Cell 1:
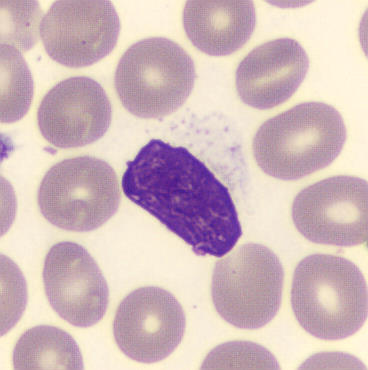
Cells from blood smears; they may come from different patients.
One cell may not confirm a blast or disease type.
Lysed cell.
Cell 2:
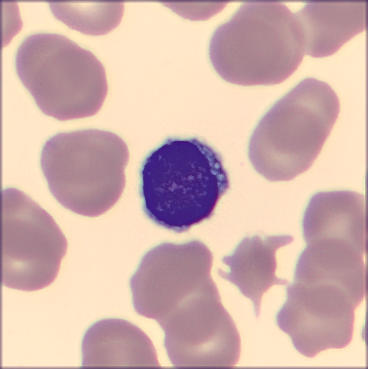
Lymphocyte.
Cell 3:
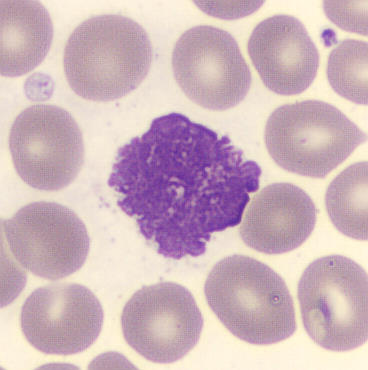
Lysed cell.
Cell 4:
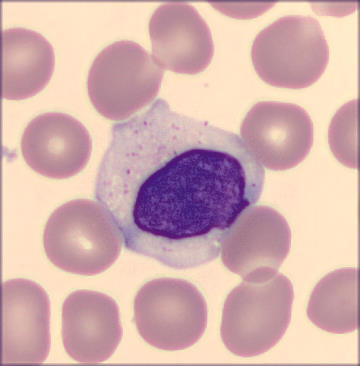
Large granular lymphocyte.
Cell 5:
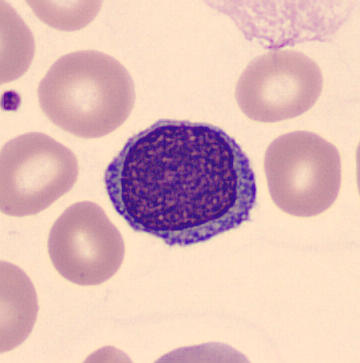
Marginal zone lymphoma cell.
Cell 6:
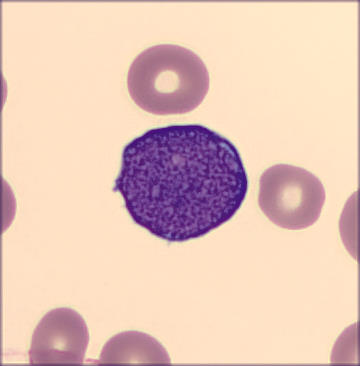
Lymphoblast.